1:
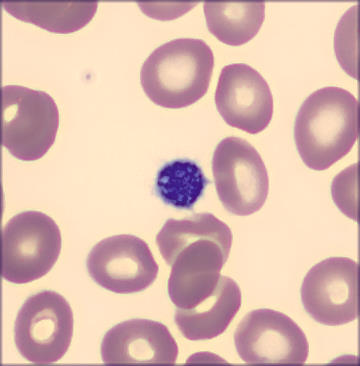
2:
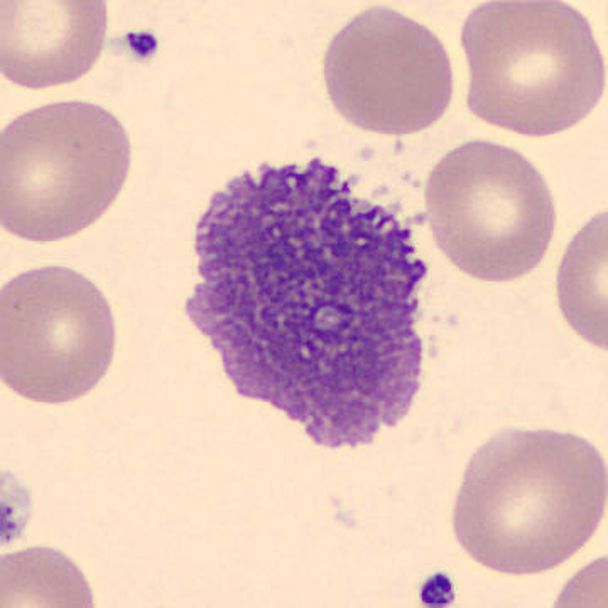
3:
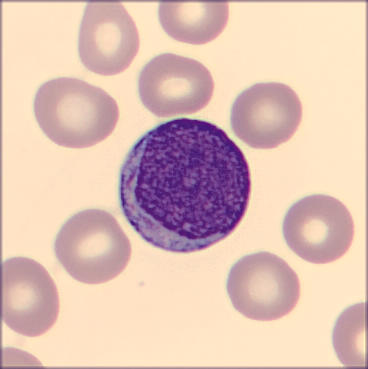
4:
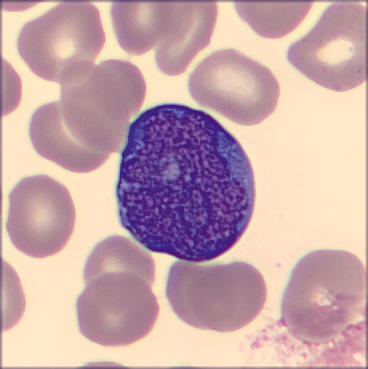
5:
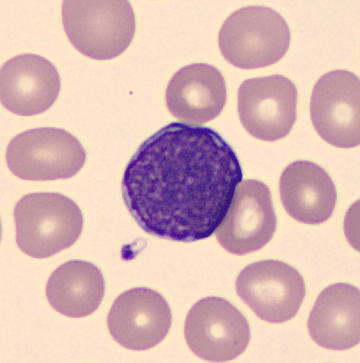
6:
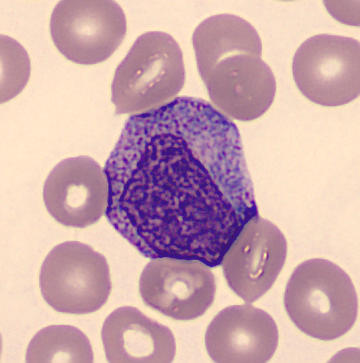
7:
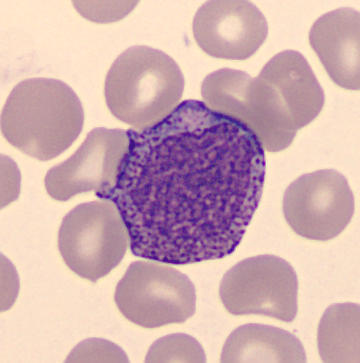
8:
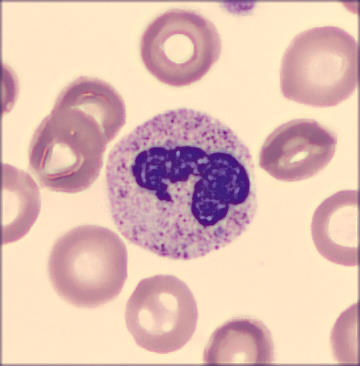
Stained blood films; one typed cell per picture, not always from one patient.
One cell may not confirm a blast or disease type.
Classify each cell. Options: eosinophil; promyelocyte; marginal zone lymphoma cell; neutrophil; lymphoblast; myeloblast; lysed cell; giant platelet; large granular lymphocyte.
1: giant platelet
2: lysed cell
3: myeloblast
4: myeloblast
5: lymphoblast
6: promyelocyte
7: promyelocyte
8: neutrophil